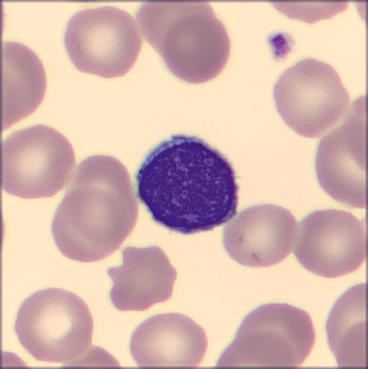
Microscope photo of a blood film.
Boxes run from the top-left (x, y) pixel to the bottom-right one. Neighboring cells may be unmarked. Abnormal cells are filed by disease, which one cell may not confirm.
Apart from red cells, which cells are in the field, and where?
Lymphocyte: (134, 131) to (239, 236)